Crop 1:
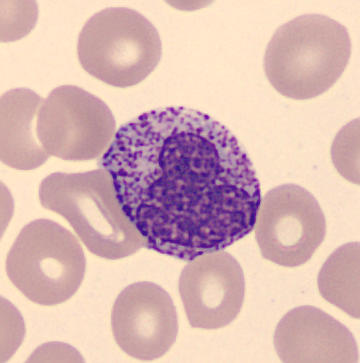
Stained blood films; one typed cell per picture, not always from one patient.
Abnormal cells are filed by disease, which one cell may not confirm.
Metamyelocyte.
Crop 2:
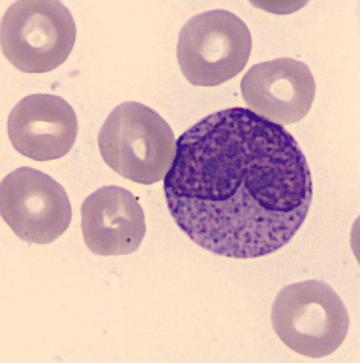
Metamyelocyte.